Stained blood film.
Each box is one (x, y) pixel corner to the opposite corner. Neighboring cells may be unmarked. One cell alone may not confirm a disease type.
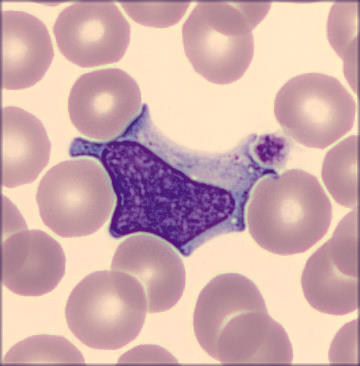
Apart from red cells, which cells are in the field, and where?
Hyperbasophilic/activated lymphocyte: (47, 92) to (201, 238)